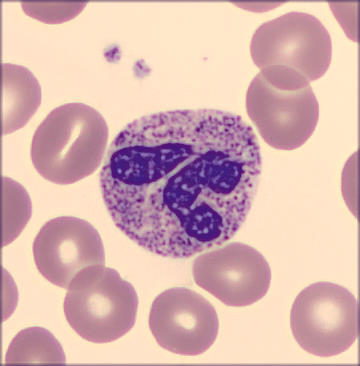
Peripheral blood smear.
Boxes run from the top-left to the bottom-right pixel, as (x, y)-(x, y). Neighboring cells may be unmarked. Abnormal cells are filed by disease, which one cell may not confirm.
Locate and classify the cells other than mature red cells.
Neutrophil: (98, 104)-(262, 259)